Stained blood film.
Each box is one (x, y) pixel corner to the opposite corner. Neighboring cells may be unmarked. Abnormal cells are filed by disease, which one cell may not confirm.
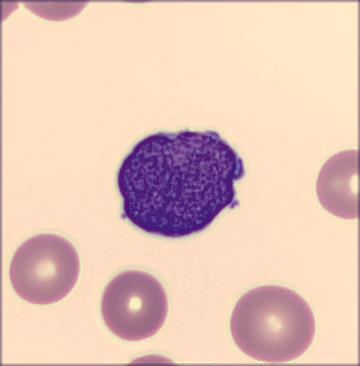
(116, 126) to (243, 240): lymphoblast